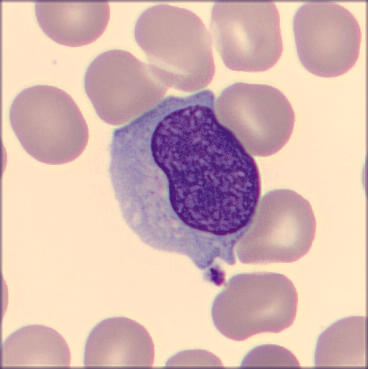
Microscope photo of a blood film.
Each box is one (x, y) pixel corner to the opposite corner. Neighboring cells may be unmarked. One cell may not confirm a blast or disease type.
Hyperbasophilic/activated lymphocyte: (106, 91) to (261, 269)